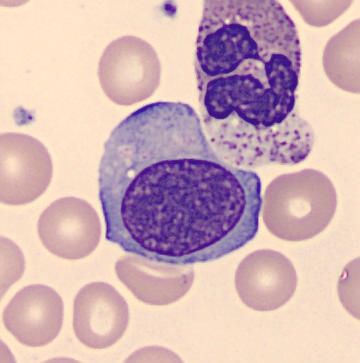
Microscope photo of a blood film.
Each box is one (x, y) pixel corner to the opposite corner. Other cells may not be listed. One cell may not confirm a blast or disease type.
Hyperbasophilic/activated lymphocyte: (94, 101) to (258, 268)